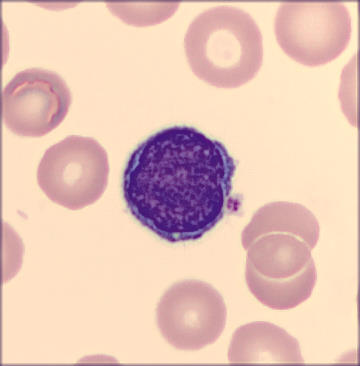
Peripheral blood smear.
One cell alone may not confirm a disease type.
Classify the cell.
Lymphocyte.